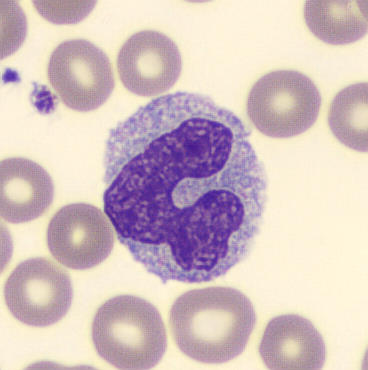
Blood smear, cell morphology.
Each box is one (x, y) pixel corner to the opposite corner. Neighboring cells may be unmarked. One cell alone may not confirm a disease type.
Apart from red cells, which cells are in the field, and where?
Monocyte: (97, 87) to (268, 289)